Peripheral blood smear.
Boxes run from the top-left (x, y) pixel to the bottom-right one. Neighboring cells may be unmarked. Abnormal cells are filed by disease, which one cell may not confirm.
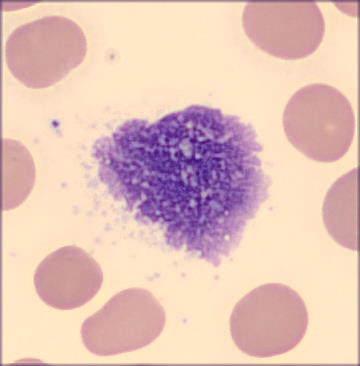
Lysed cell: (91, 101) to (268, 267)